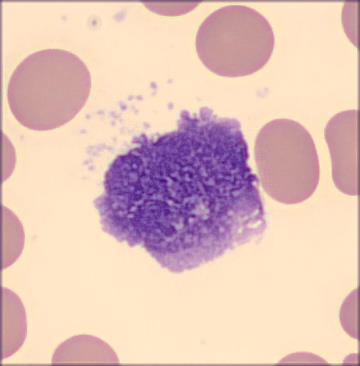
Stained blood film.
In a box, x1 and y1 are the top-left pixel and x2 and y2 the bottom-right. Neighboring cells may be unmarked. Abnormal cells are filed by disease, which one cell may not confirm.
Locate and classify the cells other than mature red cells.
Lysed cell: x1=94 y1=108 x2=266 y2=273